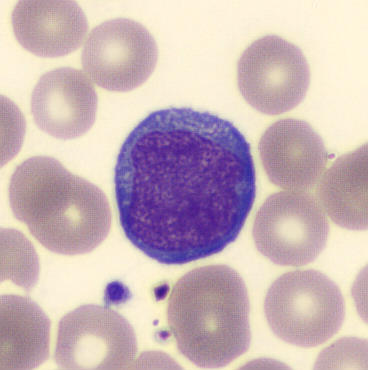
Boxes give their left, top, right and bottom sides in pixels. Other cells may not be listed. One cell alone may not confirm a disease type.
Peripheral blood smear.
Hyperbasophilic/activated lymphocyte: left=112, top=104, right=259, bottom=266